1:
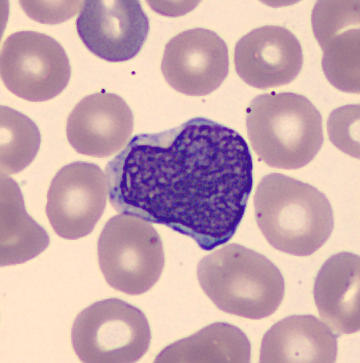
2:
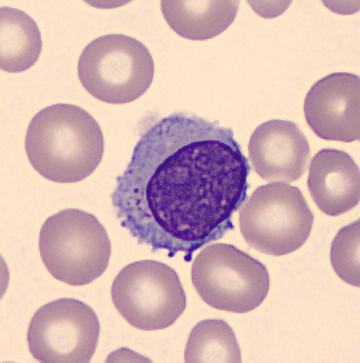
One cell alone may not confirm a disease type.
Separate pictures from peripheral blood smears.
1: myeloblast
2: large granular lymphocyte